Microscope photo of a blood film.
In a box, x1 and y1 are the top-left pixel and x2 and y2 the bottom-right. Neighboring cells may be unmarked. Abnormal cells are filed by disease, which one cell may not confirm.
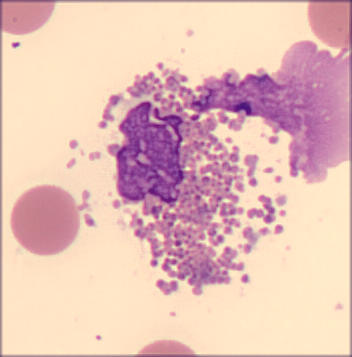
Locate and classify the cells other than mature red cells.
Eosinophil: x1=112 y1=61 x2=300 y2=312
Lysed cell: x1=275 y1=43 x2=350 y2=182